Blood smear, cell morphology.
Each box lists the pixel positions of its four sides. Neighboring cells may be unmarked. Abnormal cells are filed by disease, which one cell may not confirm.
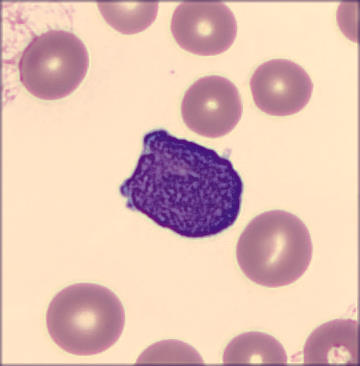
left=119, top=128, right=244, bottom=239: lymphoblast